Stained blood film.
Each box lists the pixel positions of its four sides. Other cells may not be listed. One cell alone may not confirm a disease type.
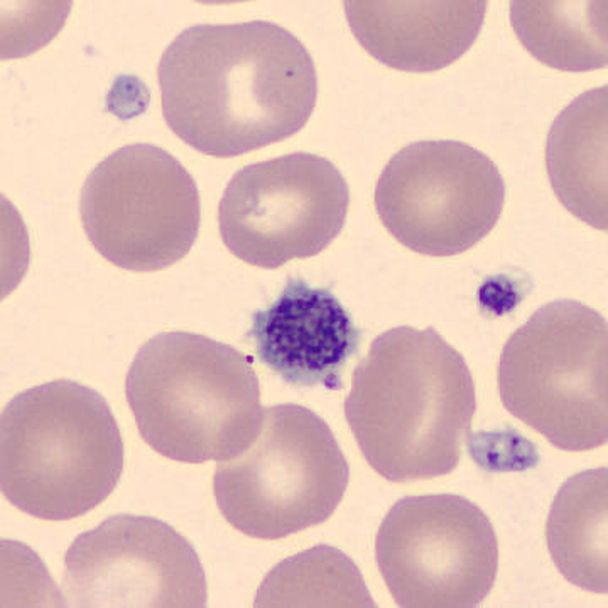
left=231, top=281, right=359, bottom=437: giant platelet